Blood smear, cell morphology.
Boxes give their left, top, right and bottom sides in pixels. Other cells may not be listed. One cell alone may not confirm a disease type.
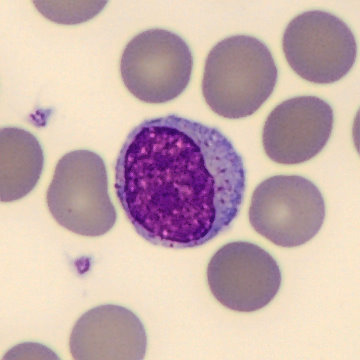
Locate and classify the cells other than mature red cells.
Lymphocyte: left=109, top=112, right=248, bottom=252